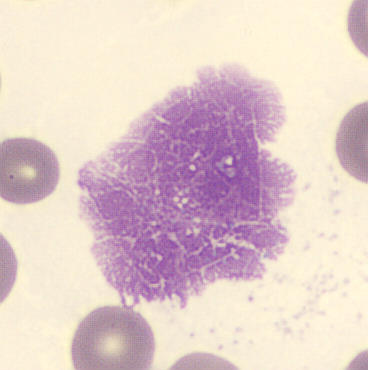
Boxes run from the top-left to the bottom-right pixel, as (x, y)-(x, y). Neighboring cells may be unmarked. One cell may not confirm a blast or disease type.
Peripheral blood smear.
Lysed cell: (75, 62)-(299, 311)